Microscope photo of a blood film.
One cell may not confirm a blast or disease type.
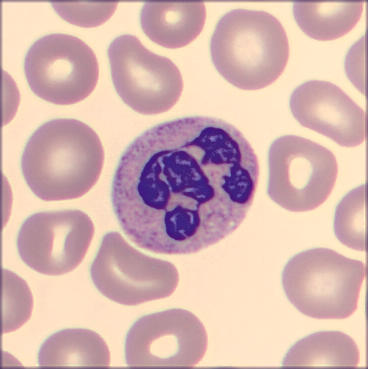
The cell is a neutrophil.